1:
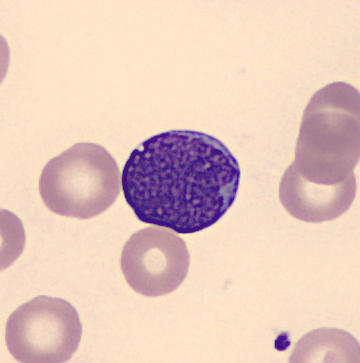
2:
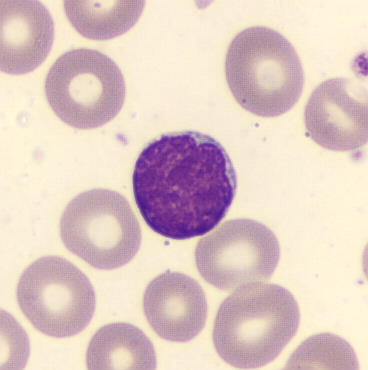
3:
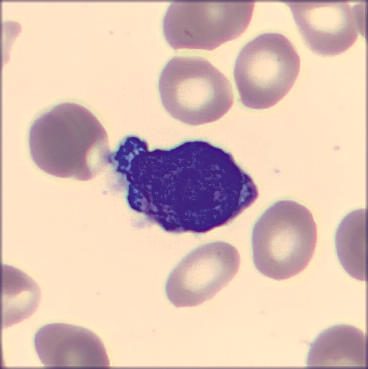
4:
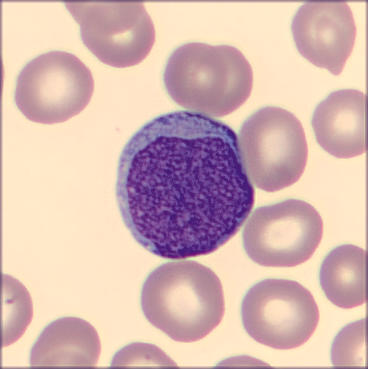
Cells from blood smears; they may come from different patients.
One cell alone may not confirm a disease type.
1: lymphoblast
2: mantle cell lymphoma cell
3: acute promyelocytic leukemia (AML-M3) cell
4: myeloblast